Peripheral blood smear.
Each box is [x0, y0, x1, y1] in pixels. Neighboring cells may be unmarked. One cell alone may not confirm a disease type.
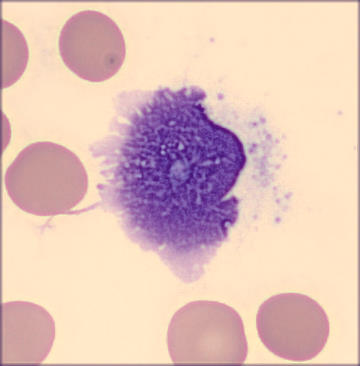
[91, 83, 249, 283]: lysed cell